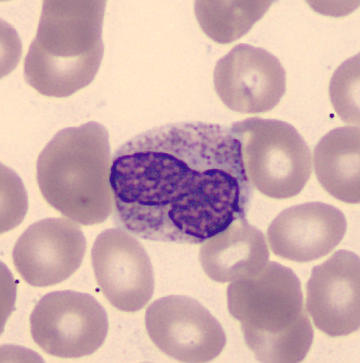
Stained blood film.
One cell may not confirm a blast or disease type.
Cell type: metamyelocyte.